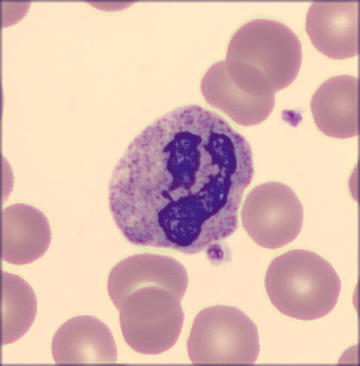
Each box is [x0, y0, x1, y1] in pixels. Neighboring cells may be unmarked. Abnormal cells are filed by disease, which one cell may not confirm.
Peripheral blood smear.
Neutrophil: [106, 103, 253, 256]